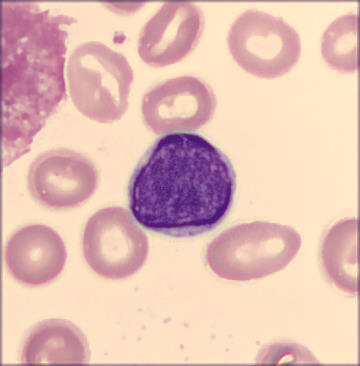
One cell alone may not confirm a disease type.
Stained blood film.
Classified as a chronic lymphocytic leukemia cell.